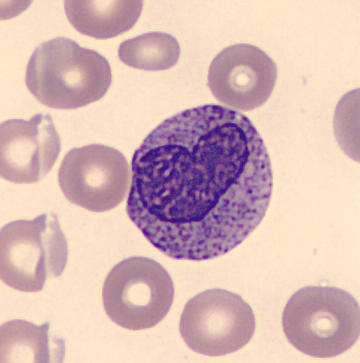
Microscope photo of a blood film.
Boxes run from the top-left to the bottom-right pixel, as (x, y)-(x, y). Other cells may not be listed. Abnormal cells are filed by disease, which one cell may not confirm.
(125, 103)-(275, 263): metamyelocyte